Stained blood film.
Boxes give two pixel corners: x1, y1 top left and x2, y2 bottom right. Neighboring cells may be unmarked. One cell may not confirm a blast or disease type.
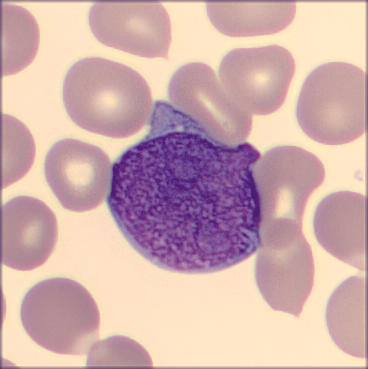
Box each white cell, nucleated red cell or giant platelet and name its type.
Myeloblast: x1=104 y1=102 x2=263 y2=275